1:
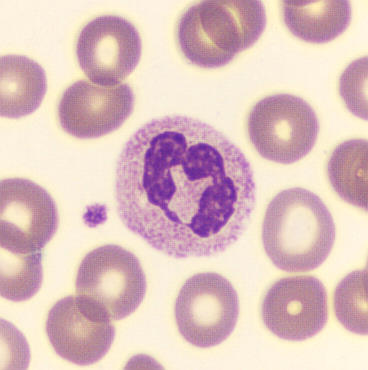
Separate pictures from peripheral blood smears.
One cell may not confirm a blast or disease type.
Neutrophil.
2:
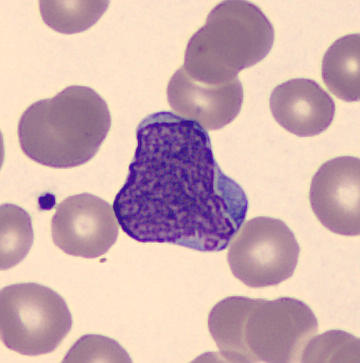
Lymphoblast.
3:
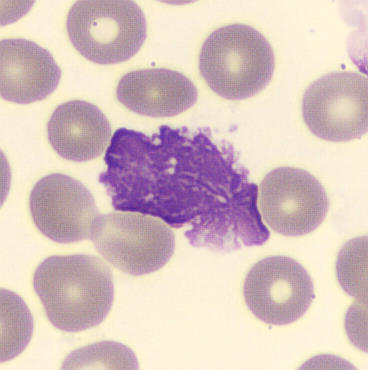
Lysed cell.
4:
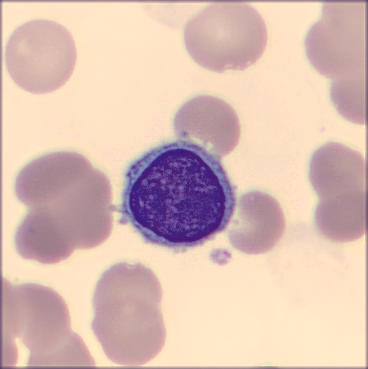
Marginal zone lymphoma cell.
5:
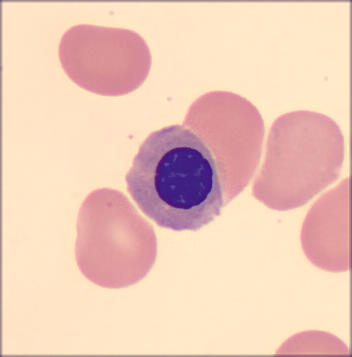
Erythroblast.
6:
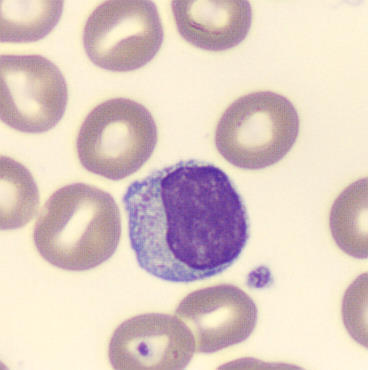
Large granular lymphocyte.